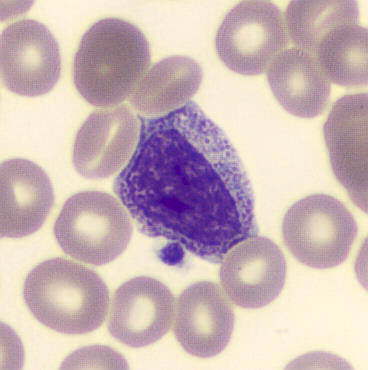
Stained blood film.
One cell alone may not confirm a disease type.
This is a myelocyte.